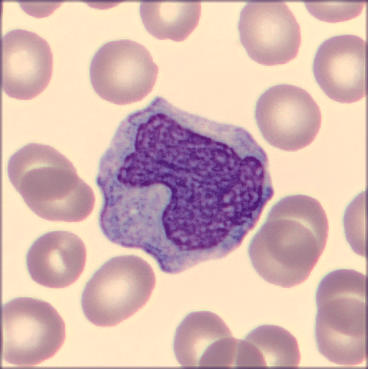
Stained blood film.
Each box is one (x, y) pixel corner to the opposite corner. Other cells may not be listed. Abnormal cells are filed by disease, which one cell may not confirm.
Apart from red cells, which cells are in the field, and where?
Monocyte: (93, 97) to (273, 275)